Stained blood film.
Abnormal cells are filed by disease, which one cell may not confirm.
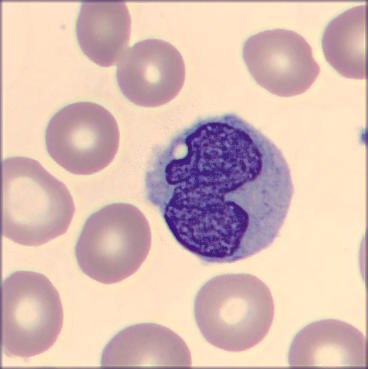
Monocyte.